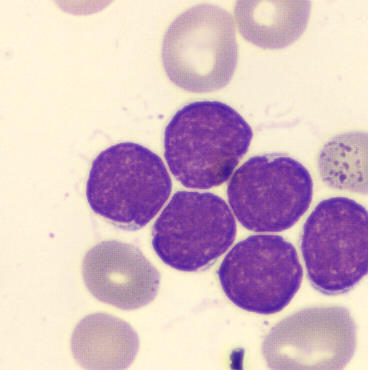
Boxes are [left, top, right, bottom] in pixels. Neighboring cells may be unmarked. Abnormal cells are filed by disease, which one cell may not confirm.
Blood smear, cell morphology.
6 cells are marked: follicular lymphoma cell (6).
Follicular lymphoma cell: [84, 138, 169, 232]
Follicular lymphoma cell: [151, 190, 235, 272]
Follicular lymphoma cell: [161, 98, 251, 189]
Follicular lymphoma cell: [219, 236, 284, 318]
Follicular lymphoma cell: [226, 151, 313, 232]
Follicular lymphoma cell: [287, 193, 355, 299]